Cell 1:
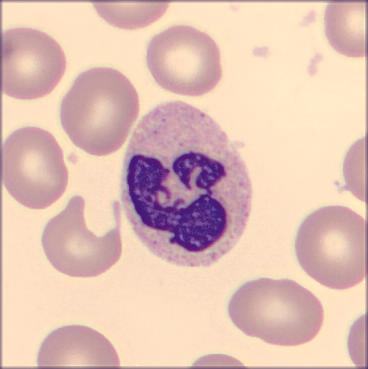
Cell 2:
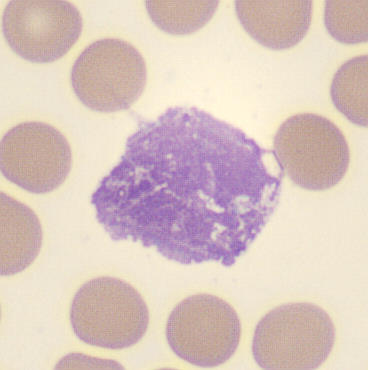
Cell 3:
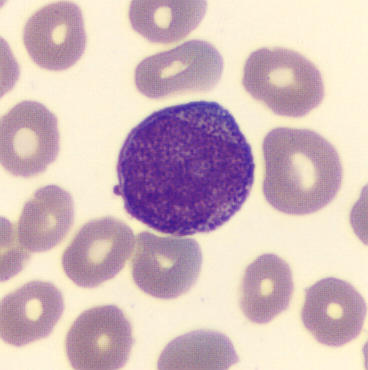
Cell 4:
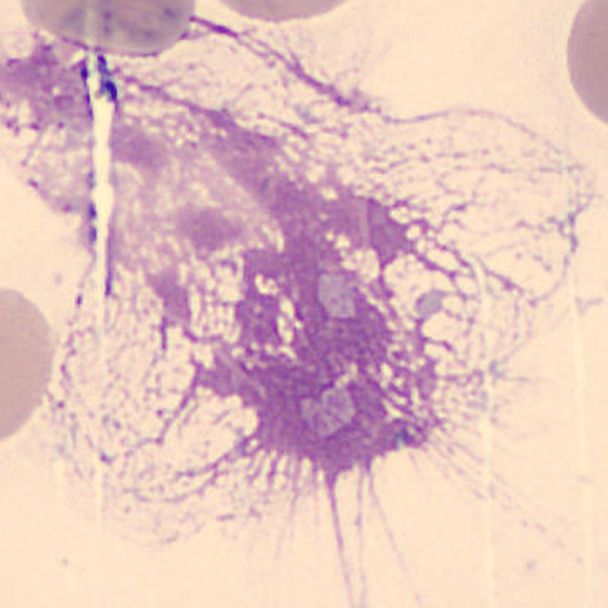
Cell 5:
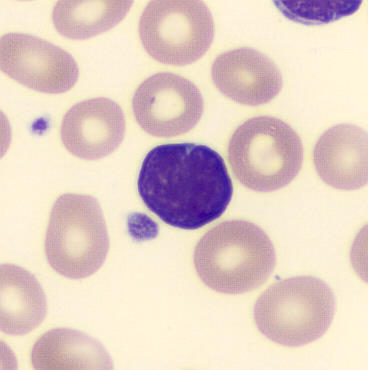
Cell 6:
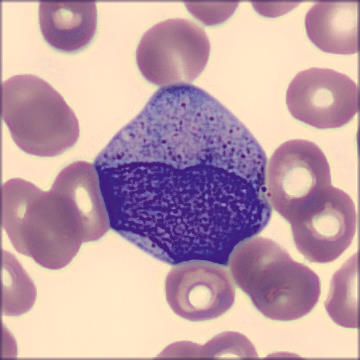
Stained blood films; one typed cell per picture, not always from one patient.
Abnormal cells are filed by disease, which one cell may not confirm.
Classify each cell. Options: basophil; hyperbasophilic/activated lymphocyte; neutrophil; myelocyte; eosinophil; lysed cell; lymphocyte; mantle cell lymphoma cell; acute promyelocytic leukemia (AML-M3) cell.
Cell 1: neutrophil
Cell 2: lysed cell
Cell 3: acute promyelocytic leukemia (AML-M3) cell
Cell 4: lysed cell
Cell 5: mantle cell lymphoma cell
Cell 6: acute promyelocytic leukemia (AML-M3) cell